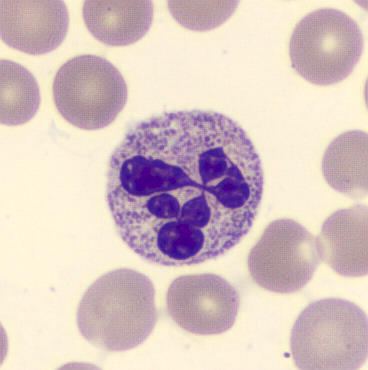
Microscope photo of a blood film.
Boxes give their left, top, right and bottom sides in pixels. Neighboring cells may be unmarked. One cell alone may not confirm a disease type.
left=103, top=106, right=267, bottom=269: neutrophil